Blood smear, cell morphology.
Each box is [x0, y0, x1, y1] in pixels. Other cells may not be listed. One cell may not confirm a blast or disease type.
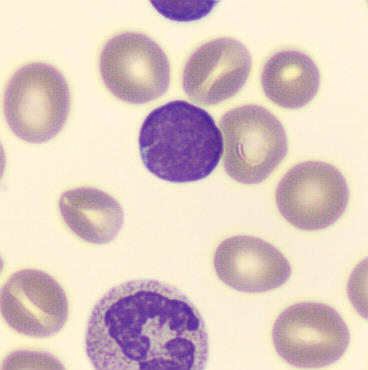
Follicular lymphoma cell: [135, 100, 222, 184]